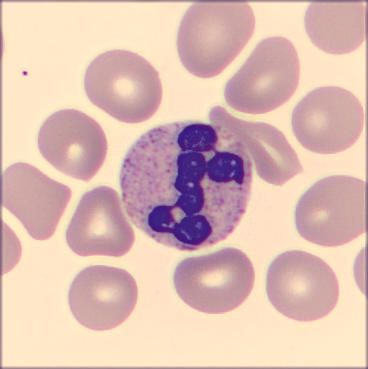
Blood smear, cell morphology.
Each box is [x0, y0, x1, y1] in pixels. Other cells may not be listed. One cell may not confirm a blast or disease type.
[117, 110, 255, 254]: neutrophil